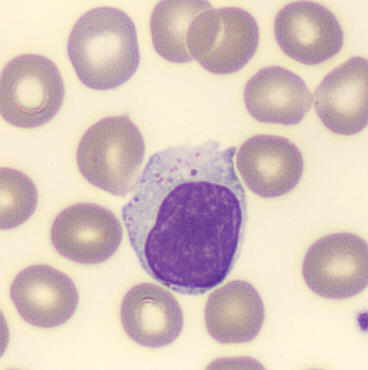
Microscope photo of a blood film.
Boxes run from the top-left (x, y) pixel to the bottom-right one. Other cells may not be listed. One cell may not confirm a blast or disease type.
Large granular lymphocyte: (122, 140) to (250, 297)